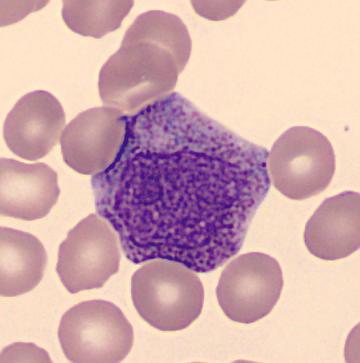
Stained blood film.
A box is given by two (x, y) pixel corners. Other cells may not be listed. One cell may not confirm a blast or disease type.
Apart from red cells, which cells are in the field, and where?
Promyelocyte: (89, 91)-(270, 276)